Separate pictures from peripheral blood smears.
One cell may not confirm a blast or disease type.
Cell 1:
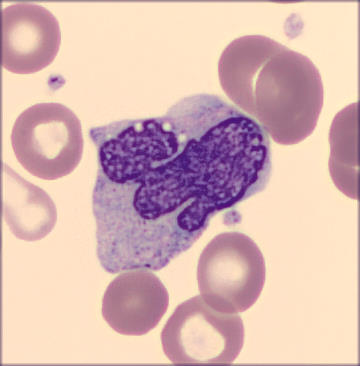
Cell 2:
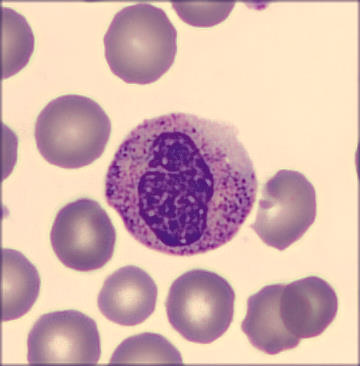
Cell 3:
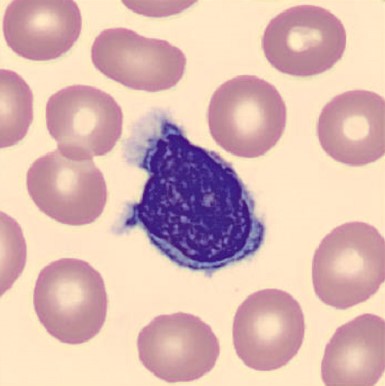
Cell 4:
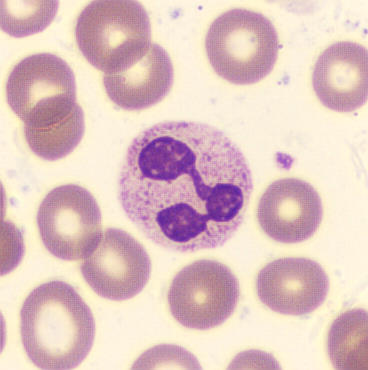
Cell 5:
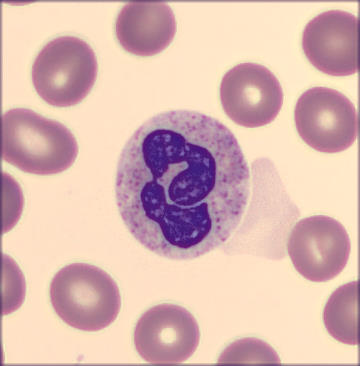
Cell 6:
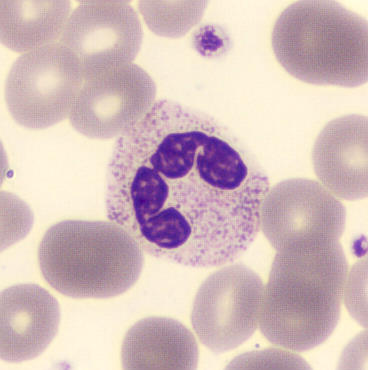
Cell 1: monocyte
Cell 2: metamyelocyte
Cell 3: lymphocyte
Cell 4: neutrophil
Cell 5: neutrophil
Cell 6: neutrophil